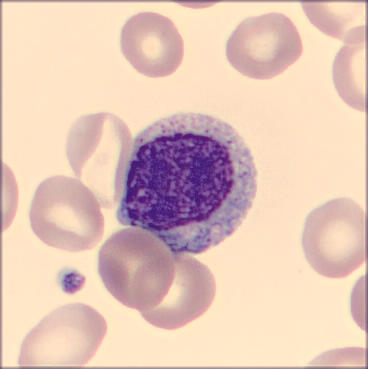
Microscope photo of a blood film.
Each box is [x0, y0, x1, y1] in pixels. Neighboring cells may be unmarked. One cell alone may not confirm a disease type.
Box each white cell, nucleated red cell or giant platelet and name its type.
Large granular lymphocyte: [116, 108, 257, 255]